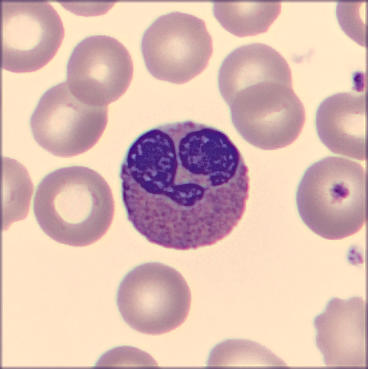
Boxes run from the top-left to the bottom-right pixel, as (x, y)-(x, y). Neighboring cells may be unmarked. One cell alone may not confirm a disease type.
Blood smear, cell morphology.
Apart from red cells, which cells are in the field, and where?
Eosinophil: (117, 117)-(250, 253)